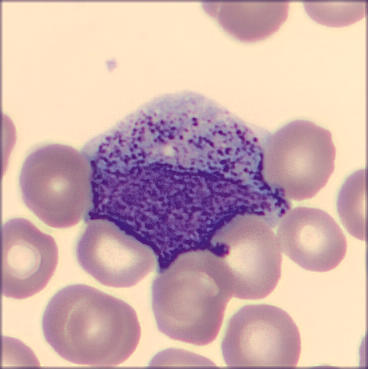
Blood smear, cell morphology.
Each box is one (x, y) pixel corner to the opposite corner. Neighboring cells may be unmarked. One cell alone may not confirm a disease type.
Myelocyte: (76, 89) to (286, 272)